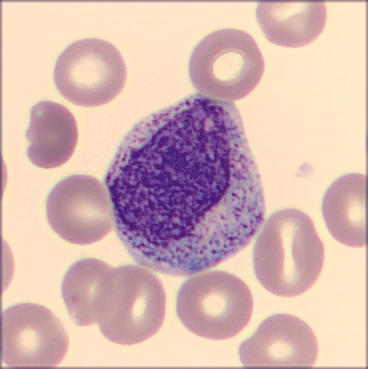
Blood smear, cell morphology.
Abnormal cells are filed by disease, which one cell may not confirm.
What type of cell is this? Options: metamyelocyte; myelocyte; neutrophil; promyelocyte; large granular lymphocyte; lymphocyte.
This is a myelocyte.